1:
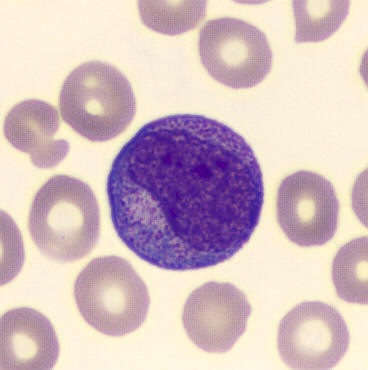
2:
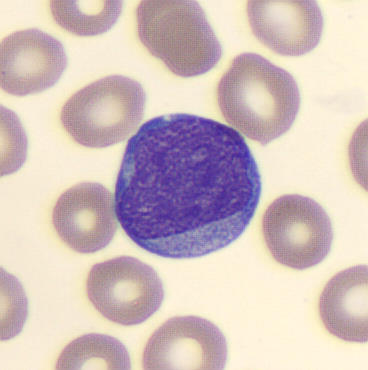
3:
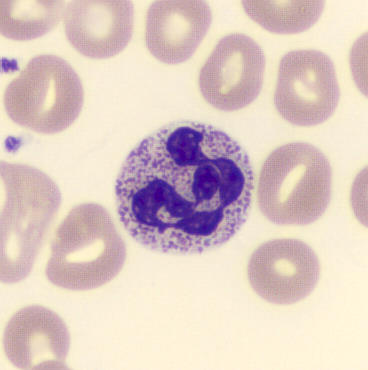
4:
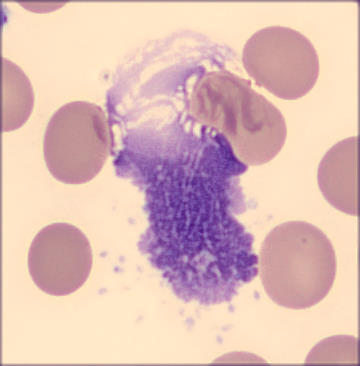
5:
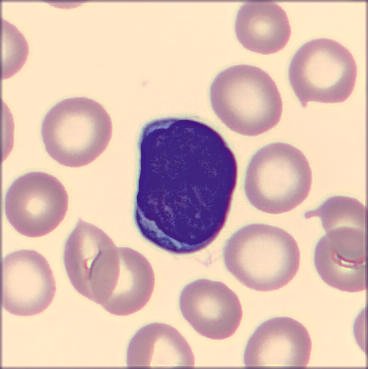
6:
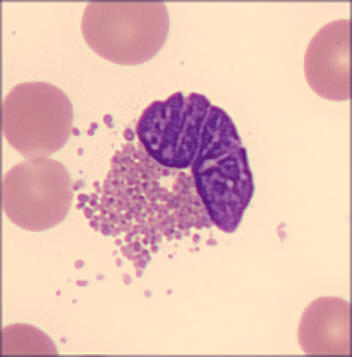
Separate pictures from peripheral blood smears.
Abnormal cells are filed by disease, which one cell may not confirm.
1: promyelocyte
2: myeloblast
3: neutrophil
4: lysed cell
5: Sézary cell
6: eosinophil